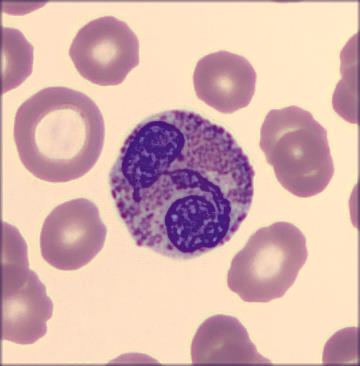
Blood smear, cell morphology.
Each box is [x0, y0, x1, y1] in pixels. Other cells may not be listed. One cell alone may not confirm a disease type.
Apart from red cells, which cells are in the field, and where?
Eosinophil: [107, 107, 256, 261]